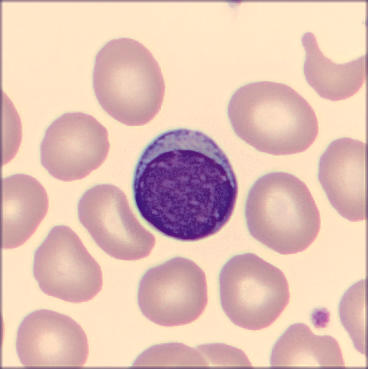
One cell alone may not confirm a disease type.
Stained blood film.
Lymphocyte.